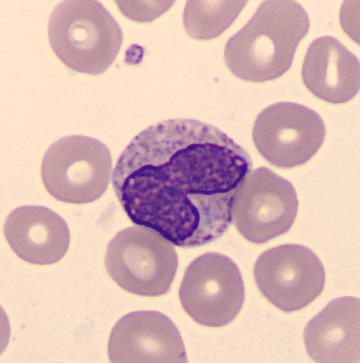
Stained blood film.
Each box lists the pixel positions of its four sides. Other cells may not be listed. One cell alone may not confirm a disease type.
left=111, top=116, right=252, bottom=251: metamyelocyte